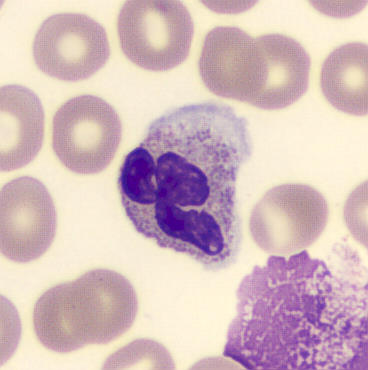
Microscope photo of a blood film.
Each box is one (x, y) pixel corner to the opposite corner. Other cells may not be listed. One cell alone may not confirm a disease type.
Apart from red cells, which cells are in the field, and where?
Neutrophil: (115, 102) to (254, 271)
Lysed cell: (204, 258) to (357, 370)